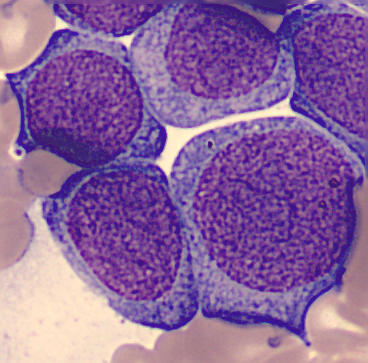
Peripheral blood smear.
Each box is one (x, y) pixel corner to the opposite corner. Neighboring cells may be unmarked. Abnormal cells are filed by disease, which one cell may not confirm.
Monoblast: (6, 26) to (151, 120)
Monoblast: (44, 165) to (204, 300)
Monoblast: (178, 103) to (368, 363)
3 cells are marked: monoblast (3).